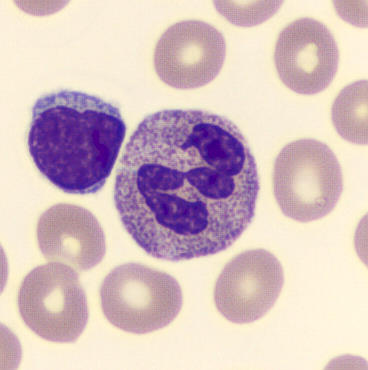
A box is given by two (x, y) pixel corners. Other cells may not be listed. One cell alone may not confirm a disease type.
Blood smear, cell morphology.
(25, 86)-(128, 195): lymphocyte
(112, 106)-(263, 263): neutrophil